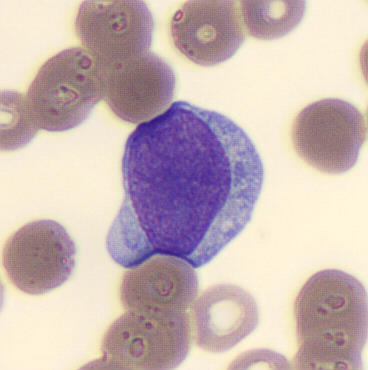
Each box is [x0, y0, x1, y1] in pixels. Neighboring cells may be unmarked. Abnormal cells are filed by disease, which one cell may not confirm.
Stained blood film.
[112, 100, 267, 268]: undifferentiated blast